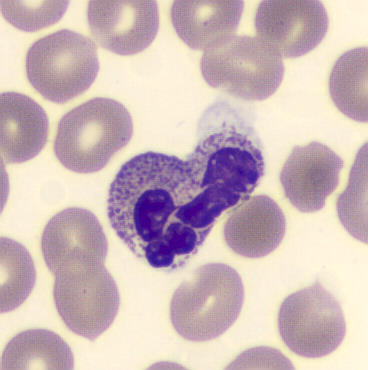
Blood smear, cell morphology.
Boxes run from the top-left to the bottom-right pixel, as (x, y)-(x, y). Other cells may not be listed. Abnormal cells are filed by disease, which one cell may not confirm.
(107, 141)-(232, 272): neutrophil